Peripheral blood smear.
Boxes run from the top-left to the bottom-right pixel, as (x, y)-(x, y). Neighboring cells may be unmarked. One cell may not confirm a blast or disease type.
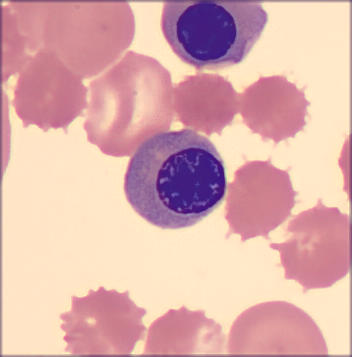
(123, 129)-(227, 231): erythroblast
(160, 0)-(268, 71): erythroblast